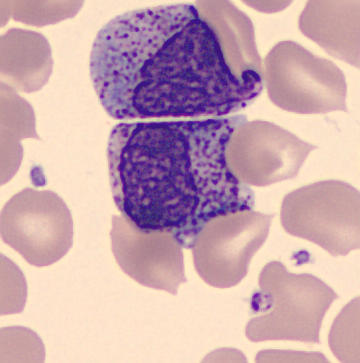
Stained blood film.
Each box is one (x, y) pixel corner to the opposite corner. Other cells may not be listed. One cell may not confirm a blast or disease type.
Myelocyte: (87, 0) to (262, 119)
Myelocyte: (103, 113) to (246, 253)